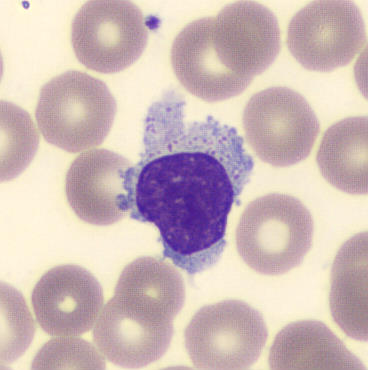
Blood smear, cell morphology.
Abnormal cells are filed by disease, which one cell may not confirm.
Large granular lymphocyte.